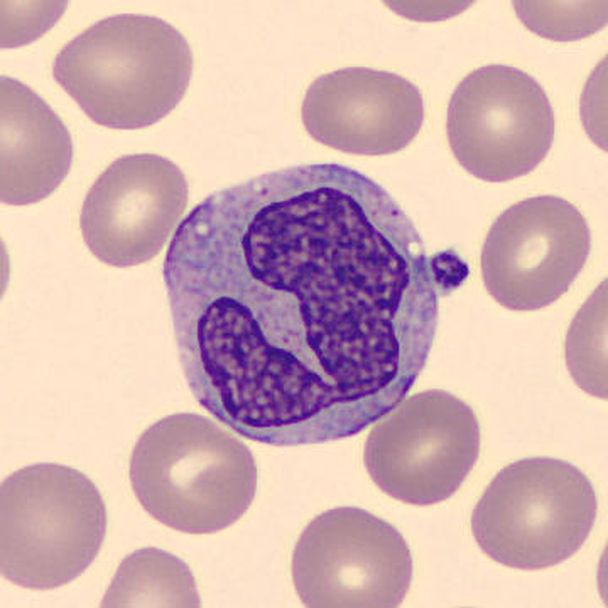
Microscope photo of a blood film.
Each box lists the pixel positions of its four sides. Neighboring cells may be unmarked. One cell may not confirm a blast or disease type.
Monocyte: left=162, top=162, right=440, bottom=450